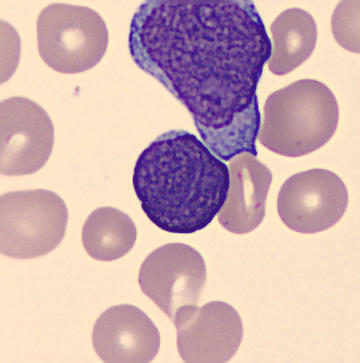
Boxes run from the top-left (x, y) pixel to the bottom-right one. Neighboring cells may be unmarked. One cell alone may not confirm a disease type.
Stained blood film.
Lymphoblast: (127, 1) to (271, 160)
Lymphoblast: (130, 128) to (230, 235)